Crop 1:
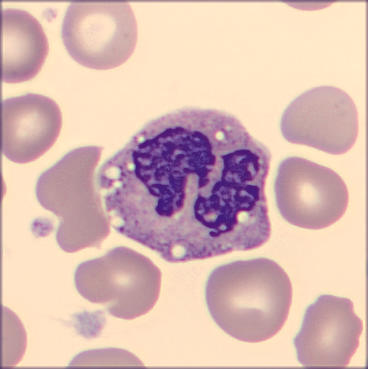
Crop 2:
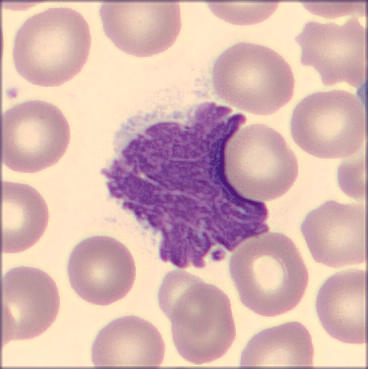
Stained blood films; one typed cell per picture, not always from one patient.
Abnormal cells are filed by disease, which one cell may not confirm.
Crop 1: neutrophil
Crop 2: lysed cell